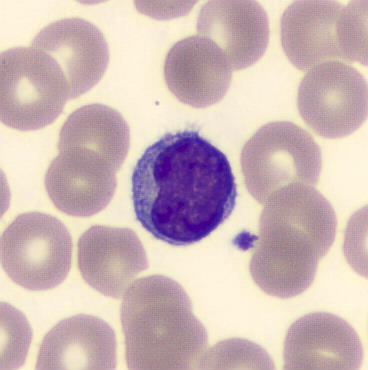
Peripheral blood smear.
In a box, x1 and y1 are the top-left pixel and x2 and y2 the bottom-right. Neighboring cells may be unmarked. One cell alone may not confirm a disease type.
x1=128 y1=126 x2=238 y2=247: lymphocyte